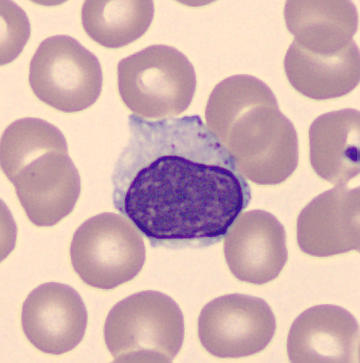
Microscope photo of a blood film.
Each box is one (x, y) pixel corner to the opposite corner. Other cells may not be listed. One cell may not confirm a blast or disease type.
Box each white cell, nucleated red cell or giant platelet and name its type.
Chronic lymphocytic leukemia cell: (109, 114) to (248, 253)